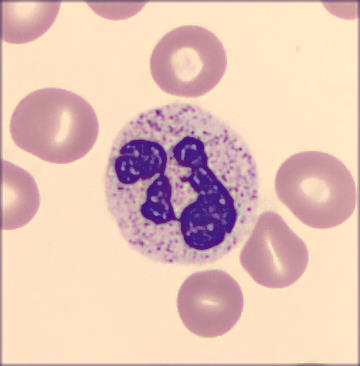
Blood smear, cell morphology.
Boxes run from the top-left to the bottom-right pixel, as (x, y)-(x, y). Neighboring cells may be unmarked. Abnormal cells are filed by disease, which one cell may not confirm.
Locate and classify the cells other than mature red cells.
Neutrophil: (102, 101)-(259, 267)